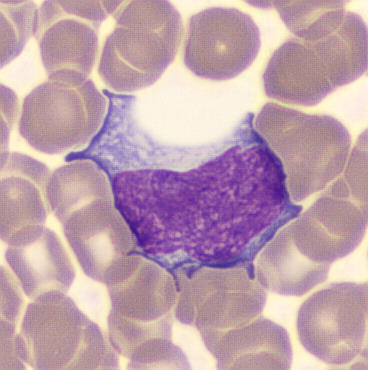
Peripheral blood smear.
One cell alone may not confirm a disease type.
This is a hyperbasophilic/activated lymphocyte.